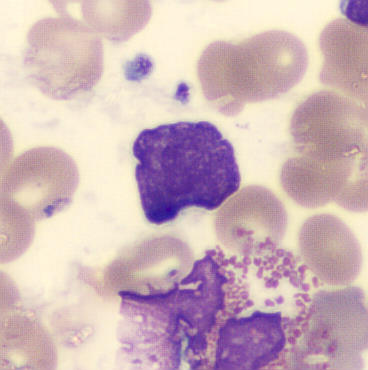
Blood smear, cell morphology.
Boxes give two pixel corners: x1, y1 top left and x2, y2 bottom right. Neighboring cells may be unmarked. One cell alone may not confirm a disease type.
Lysed cell: x1=95 y1=246 x2=354 y2=369
Follicular lymphoma cell: x1=130 y1=117 x2=242 y2=224